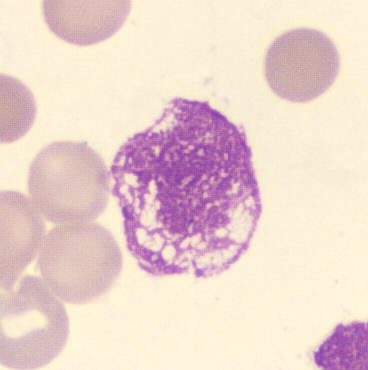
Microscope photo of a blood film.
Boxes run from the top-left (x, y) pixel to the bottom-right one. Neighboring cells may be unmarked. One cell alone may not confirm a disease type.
Follicular lymphoma cell: (102, 80) to (267, 285)